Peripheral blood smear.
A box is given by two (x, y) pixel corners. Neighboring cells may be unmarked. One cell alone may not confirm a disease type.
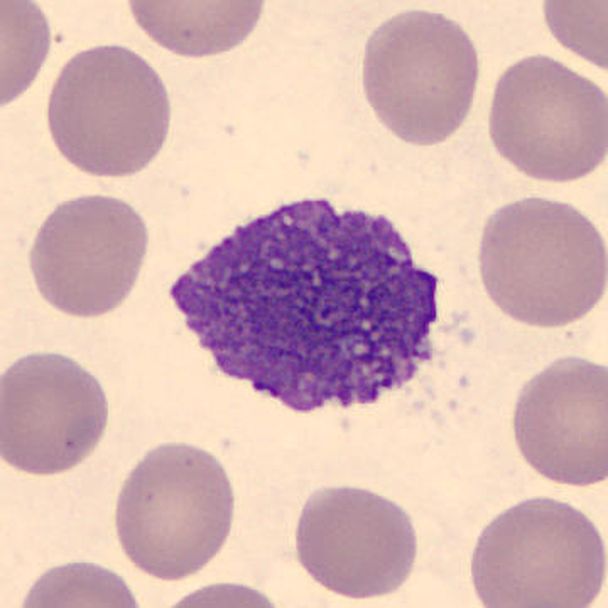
Lysed cell: (170, 195)-(440, 414)